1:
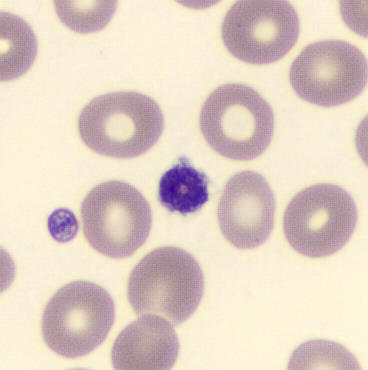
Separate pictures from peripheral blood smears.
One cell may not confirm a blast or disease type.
Giant platelet.
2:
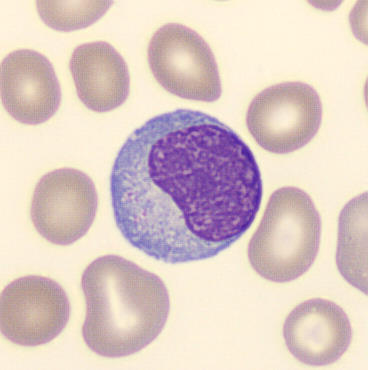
Hyperbasophilic/activated lymphocyte.
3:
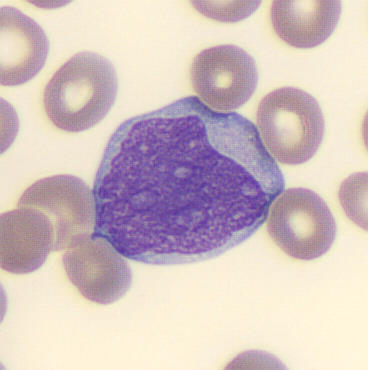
Myeloblast.
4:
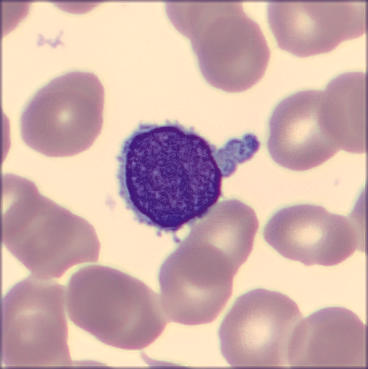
Lymphocyte.